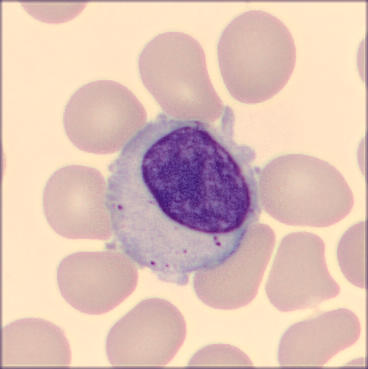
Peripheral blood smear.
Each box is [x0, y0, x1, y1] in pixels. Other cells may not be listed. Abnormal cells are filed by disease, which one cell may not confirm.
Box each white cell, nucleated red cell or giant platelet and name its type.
Large granular lymphocyte: [103, 112, 258, 286]